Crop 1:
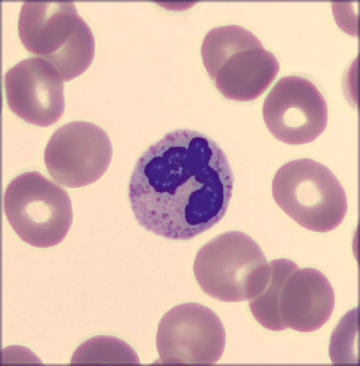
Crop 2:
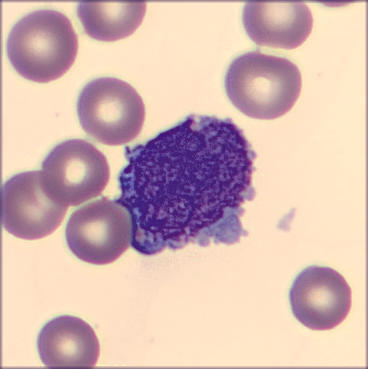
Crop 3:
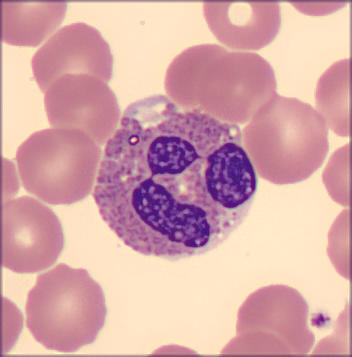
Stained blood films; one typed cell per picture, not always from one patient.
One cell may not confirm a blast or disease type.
Crop 1: neutrophil
Crop 2: lymphoblast
Crop 3: eosinophil